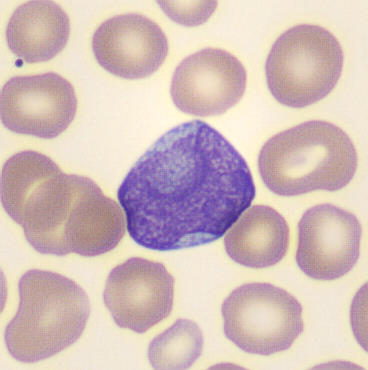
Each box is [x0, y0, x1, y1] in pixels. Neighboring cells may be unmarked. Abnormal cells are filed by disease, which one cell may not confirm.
Stained blood film.
Undifferentiated blast: [114, 114, 259, 254]